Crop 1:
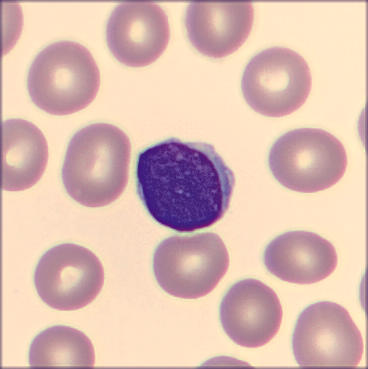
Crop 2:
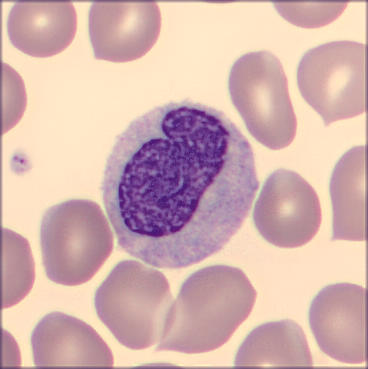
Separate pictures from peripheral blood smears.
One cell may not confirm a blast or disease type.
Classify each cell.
Crop 1: lymphocyte
Crop 2: monocyte